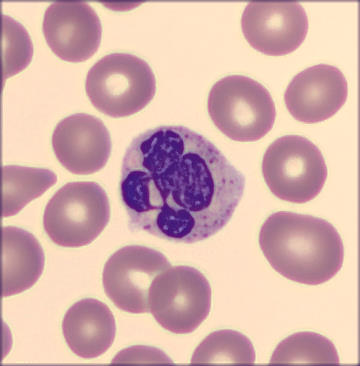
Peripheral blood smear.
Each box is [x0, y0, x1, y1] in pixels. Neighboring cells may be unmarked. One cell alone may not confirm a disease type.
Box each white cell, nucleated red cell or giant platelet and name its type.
Neutrophil: [118, 123, 244, 244]